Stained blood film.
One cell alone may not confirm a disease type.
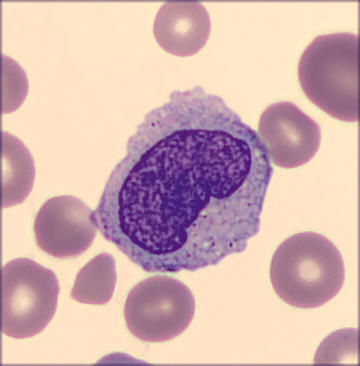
Classified as a monocyte.